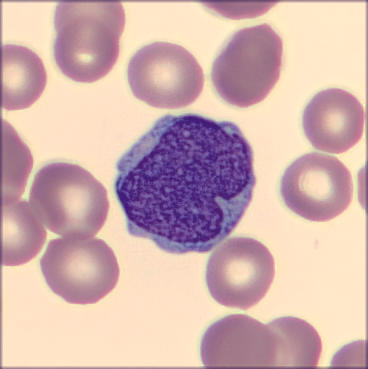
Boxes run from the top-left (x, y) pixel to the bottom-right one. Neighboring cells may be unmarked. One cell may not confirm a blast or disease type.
Peripheral blood smear.
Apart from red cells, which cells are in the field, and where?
Lymphoblast: (112, 110) to (257, 256)